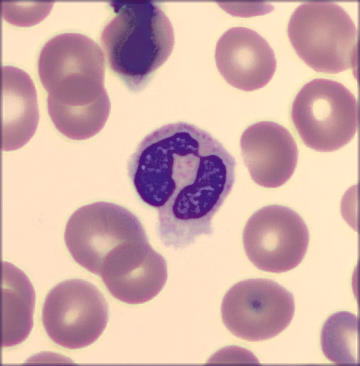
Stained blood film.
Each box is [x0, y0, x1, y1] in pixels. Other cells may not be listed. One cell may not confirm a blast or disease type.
Neutrophil: [128, 119, 236, 247]